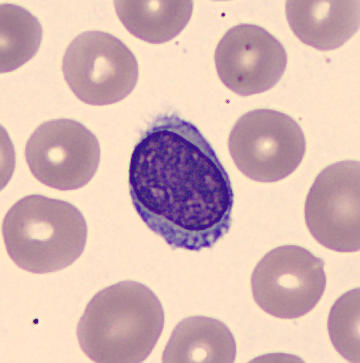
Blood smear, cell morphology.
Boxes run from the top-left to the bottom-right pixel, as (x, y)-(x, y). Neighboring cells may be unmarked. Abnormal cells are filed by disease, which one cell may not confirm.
Chronic lymphocytic leukemia cell: (126, 112)-(235, 253)